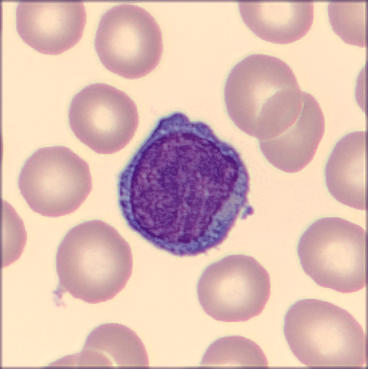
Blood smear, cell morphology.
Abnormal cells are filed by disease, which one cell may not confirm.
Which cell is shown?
Hyperbasophilic/activated lymphocyte.